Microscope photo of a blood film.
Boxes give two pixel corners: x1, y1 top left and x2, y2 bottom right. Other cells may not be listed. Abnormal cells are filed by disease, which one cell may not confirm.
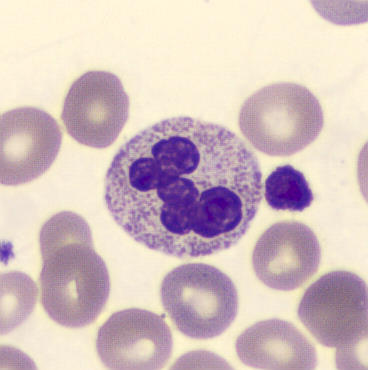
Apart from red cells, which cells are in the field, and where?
Neutrophil: x1=101 y1=113 x2=263 y2=262